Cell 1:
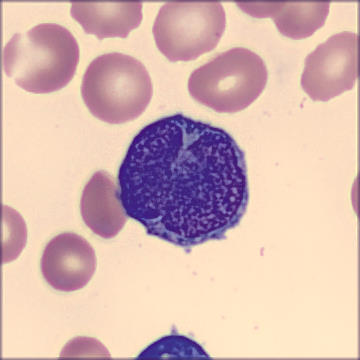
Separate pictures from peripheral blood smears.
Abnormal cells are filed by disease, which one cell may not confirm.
Acute promyelocytic leukemia (AML-M3) cell.
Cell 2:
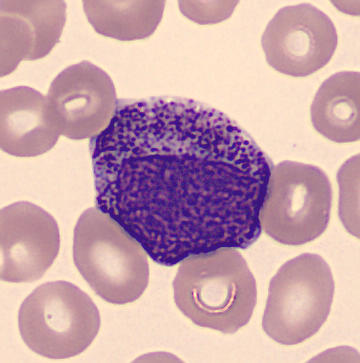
Promyelocyte.